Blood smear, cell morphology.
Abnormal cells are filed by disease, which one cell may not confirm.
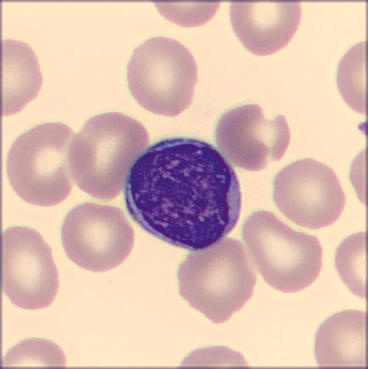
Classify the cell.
This is a chronic lymphocytic leukemia cell.